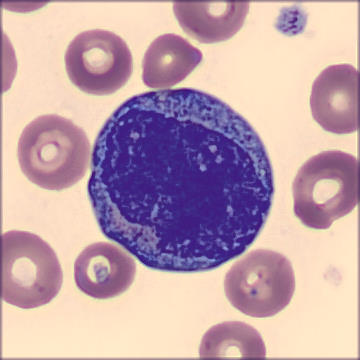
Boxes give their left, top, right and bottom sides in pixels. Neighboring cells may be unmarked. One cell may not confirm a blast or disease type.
Stained blood film.
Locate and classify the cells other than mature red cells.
Acute promyelocytic leukemia (AML-M3) cell: left=85, top=84, right=277, bottom=274